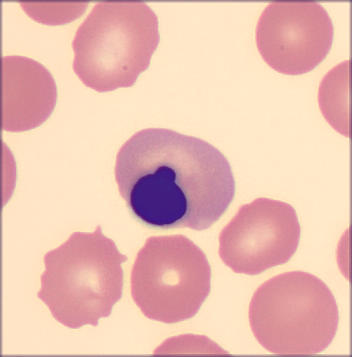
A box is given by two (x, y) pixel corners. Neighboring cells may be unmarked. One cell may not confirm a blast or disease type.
Blood smear, cell morphology.
(114, 127)-(236, 230): erythroblast